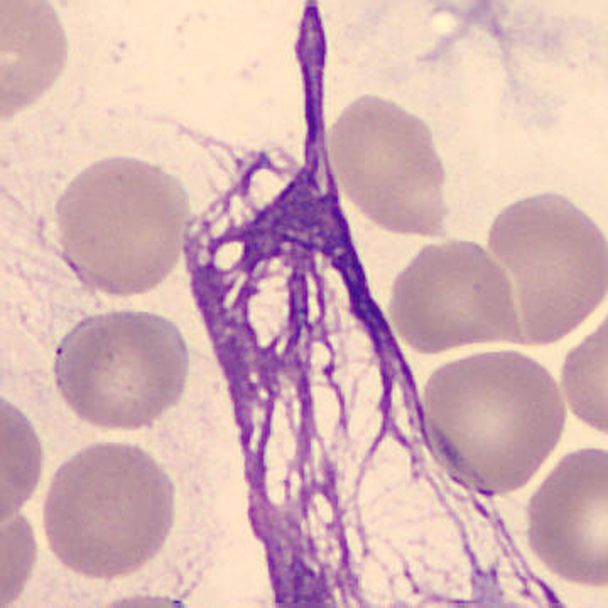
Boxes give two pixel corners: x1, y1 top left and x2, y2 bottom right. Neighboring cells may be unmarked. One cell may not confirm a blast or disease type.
Blood smear, cell morphology.
Lysed cell: x1=208 y1=181 x2=528 y2=557